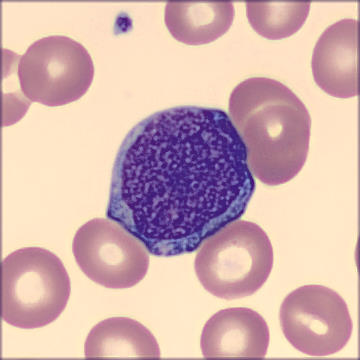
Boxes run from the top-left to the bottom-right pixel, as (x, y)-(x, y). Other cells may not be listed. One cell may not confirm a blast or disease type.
Stained blood film.
Myeloblast: (106, 104)-(255, 257)